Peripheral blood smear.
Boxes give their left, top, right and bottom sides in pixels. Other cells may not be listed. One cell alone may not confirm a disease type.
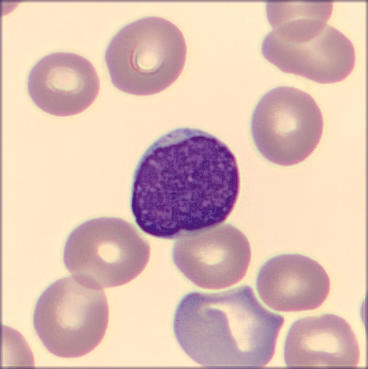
left=129, top=124, right=240, bottom=239: lymphoblast